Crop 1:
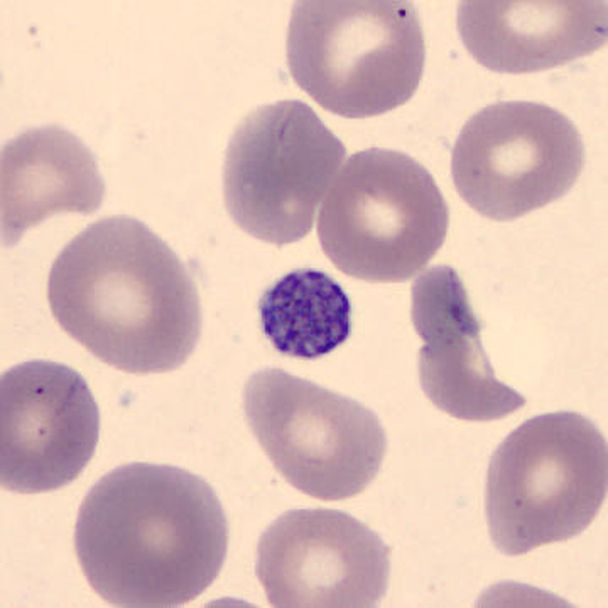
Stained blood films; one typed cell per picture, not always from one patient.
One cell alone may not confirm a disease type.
Giant platelet.
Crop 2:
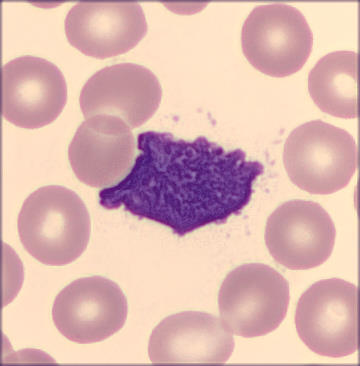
Lysed cell.